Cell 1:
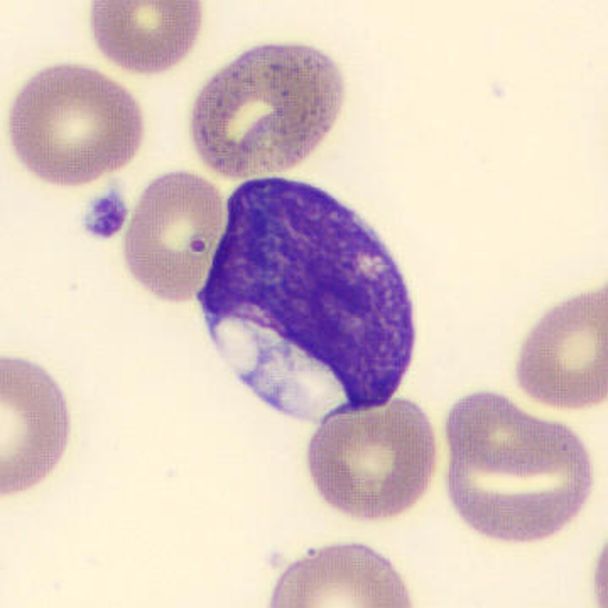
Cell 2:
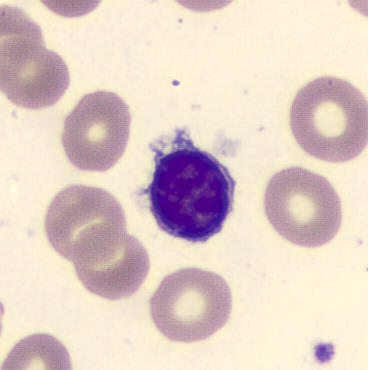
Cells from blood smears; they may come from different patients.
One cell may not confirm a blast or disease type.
Cell 1: myeloblast
Cell 2: lymphocyte